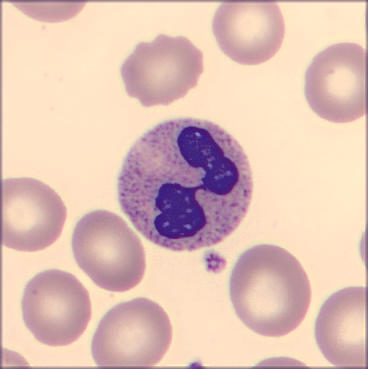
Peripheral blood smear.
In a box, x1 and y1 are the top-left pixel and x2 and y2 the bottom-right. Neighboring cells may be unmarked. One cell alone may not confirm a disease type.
Neutrophil: x1=116 y1=116 x2=254 y2=255